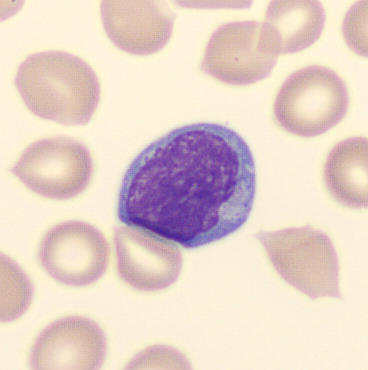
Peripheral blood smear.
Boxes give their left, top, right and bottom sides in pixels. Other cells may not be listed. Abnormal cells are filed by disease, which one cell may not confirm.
Hyperbasophilic/activated lymphocyte: left=114, top=117, right=261, bottom=251